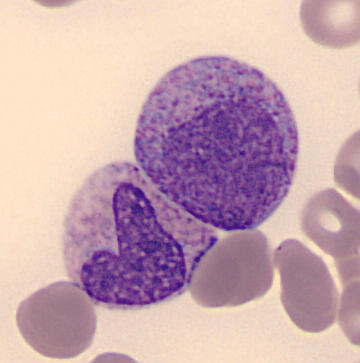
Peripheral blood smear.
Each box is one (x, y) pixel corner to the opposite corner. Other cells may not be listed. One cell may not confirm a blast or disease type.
(132, 53) to (299, 233): myelocyte